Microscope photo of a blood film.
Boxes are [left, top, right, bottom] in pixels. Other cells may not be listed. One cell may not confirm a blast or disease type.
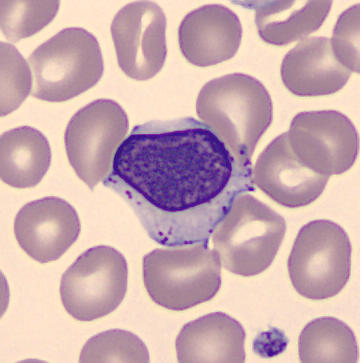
[107, 114, 236, 247]: large granular lymphocyte